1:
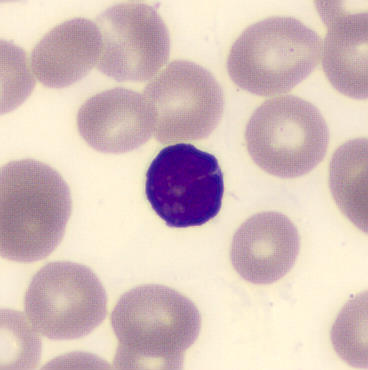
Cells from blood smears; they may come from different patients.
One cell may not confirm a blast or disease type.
Follicular lymphoma cell.
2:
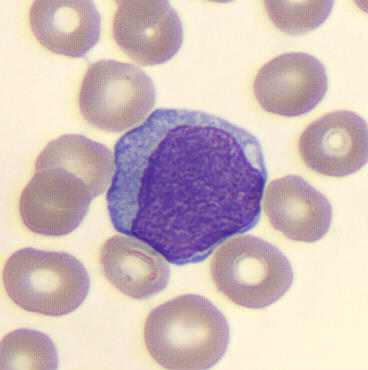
Myeloblast.